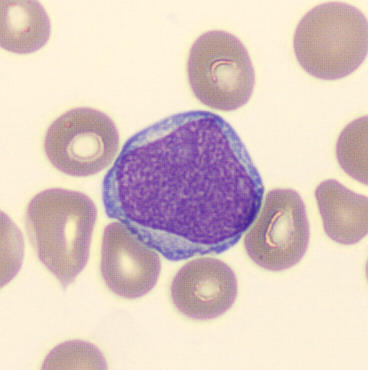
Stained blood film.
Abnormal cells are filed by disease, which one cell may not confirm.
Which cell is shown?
Monoblast.